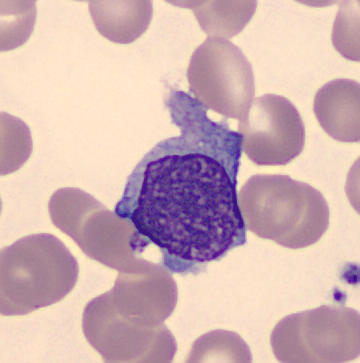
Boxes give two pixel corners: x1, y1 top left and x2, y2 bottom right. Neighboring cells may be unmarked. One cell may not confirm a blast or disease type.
Microscope photo of a blood film.
Hyperbasophilic/activated lymphocyte: x1=116 y1=93 x2=248 y2=277